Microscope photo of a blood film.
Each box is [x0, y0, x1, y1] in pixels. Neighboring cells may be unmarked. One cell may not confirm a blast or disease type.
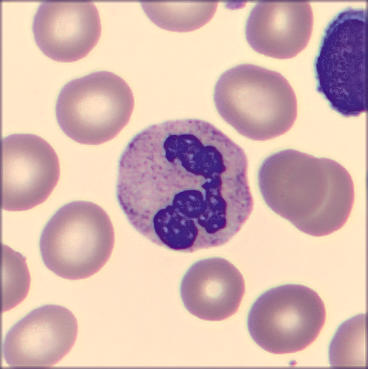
[113, 116, 252, 253]: neutrophil